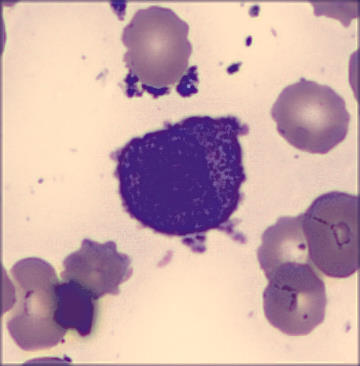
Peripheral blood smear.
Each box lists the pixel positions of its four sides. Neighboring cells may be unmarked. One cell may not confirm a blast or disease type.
left=110, top=114, right=248, bottom=238: acute promyelocytic leukemia (AML-M3) cell